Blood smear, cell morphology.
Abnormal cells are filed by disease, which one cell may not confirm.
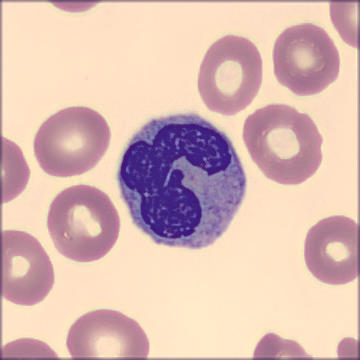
This is a monocyte.